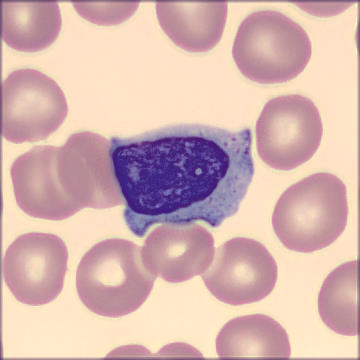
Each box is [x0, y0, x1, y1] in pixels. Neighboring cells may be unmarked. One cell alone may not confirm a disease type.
Microscope photo of a blood film.
Large granular lymphocyte: [110, 118, 256, 234]